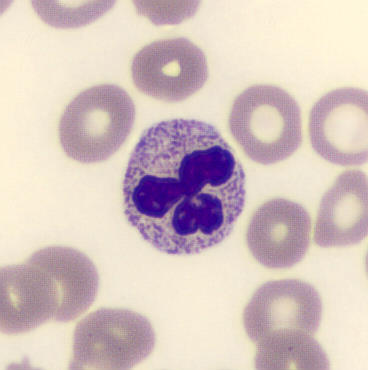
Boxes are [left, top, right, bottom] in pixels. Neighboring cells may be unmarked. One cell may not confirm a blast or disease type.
Blood smear, cell morphology.
Neutrophil: [121, 116, 250, 260]